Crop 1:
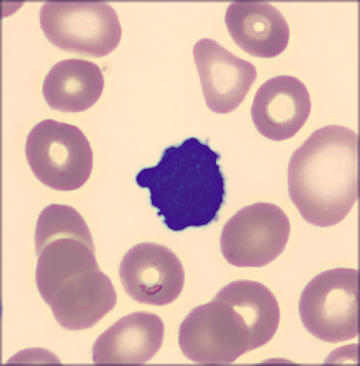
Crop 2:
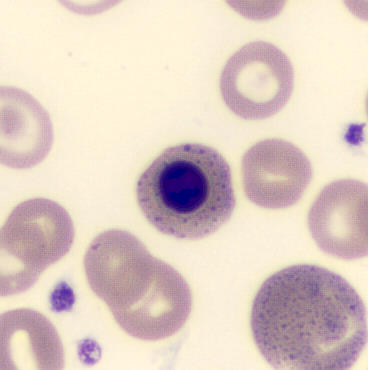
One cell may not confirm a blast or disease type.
Cells from blood smears; they may come from different patients.
Crop 1: lymphocyte
Crop 2: erythroblast